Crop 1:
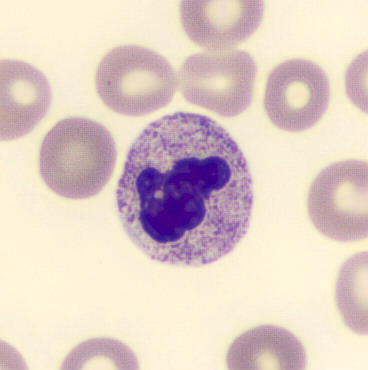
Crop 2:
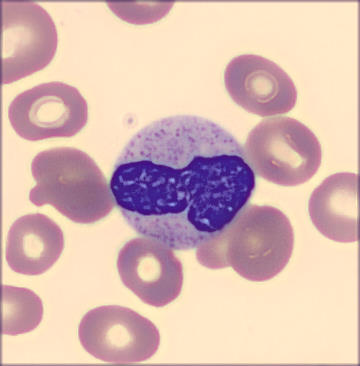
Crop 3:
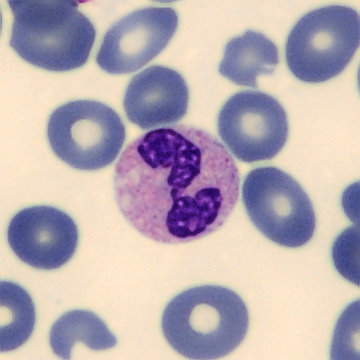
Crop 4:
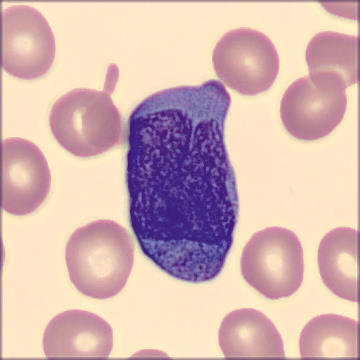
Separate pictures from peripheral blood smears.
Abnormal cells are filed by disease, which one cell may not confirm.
Crop 1: neutrophil
Crop 2: metamyelocyte
Crop 3: neutrophil
Crop 4: acute promyelocytic leukemia (AML-M3) cell